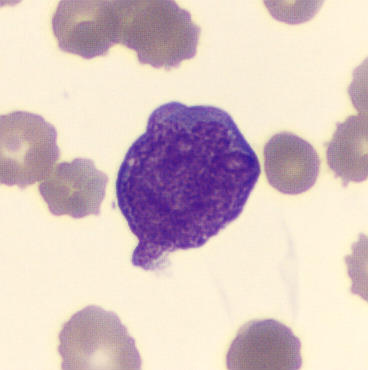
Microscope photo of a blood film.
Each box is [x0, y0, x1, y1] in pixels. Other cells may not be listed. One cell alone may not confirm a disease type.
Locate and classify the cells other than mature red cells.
Acute promyelocytic leukemia (AML-M3) cell: [113, 98, 260, 270]